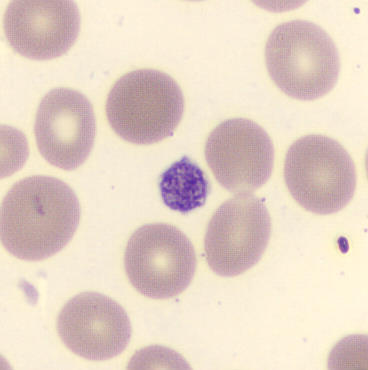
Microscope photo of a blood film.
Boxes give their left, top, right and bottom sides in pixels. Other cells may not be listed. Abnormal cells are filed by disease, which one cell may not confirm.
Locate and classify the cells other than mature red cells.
Giant platelet: left=152, top=147, right=208, bottom=222